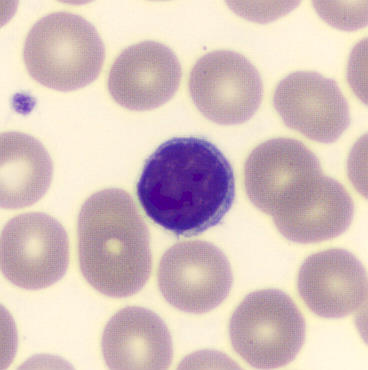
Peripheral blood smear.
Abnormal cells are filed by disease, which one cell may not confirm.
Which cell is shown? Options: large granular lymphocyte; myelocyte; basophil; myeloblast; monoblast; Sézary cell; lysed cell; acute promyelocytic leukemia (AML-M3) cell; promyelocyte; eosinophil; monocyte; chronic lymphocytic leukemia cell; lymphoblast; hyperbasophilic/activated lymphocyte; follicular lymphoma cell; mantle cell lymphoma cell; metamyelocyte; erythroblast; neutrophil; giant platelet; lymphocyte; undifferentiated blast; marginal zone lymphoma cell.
The cell is a lymphocyte.